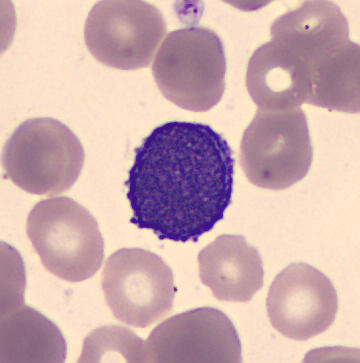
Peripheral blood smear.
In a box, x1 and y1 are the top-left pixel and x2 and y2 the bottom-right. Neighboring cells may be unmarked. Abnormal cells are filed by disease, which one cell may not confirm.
x1=124 y1=119 x2=236 y2=244: acute promyelocytic leukemia (AML-M3) cell